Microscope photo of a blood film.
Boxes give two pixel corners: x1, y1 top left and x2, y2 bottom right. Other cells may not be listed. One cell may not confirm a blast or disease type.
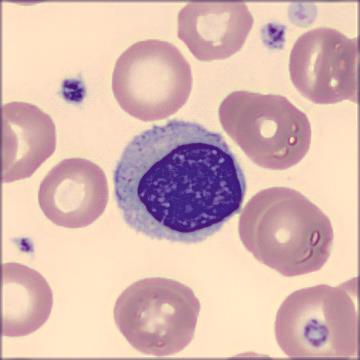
Large granular lymphocyte: x1=111 y1=118 x2=246 y2=246